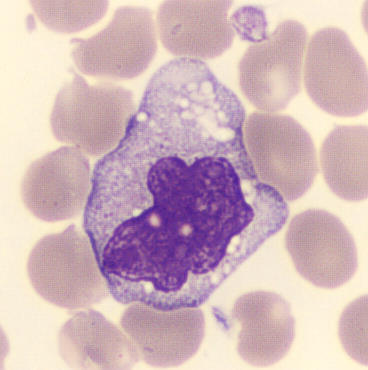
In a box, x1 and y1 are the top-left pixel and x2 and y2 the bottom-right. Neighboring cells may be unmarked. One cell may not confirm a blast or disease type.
Peripheral blood smear.
x1=86 y1=55 x2=285 y2=314: monocyte